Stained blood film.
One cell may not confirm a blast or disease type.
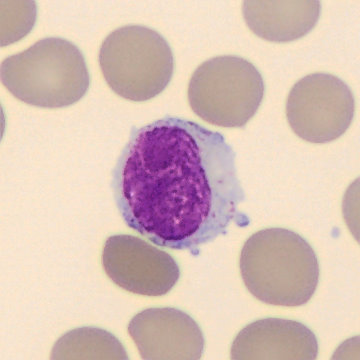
Cell type: chronic lymphocytic leukemia cell.